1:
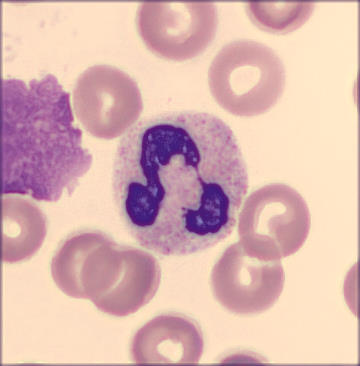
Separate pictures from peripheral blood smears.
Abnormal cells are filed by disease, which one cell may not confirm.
Neutrophil.
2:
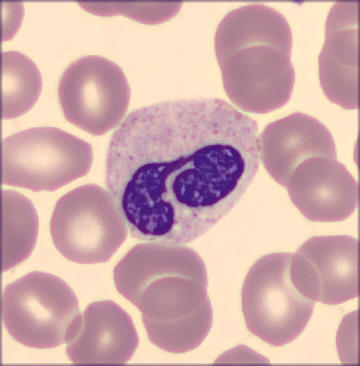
Neutrophil.
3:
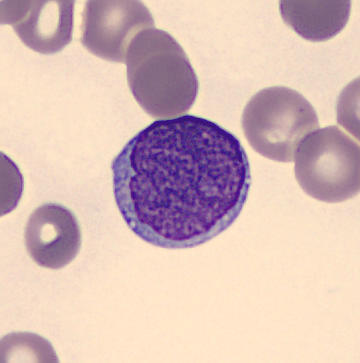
Lymphoblast.
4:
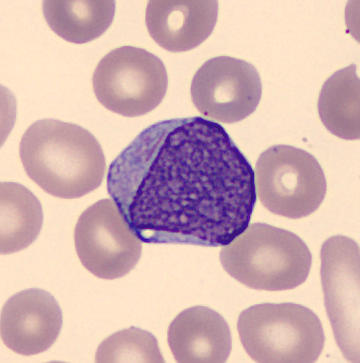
Myeloblast.
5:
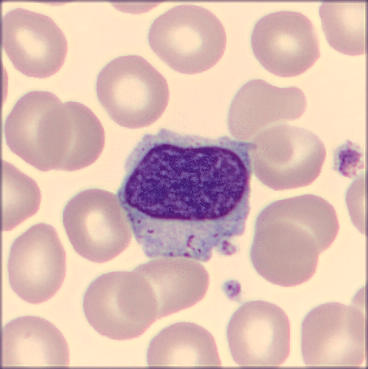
Large granular lymphocyte.
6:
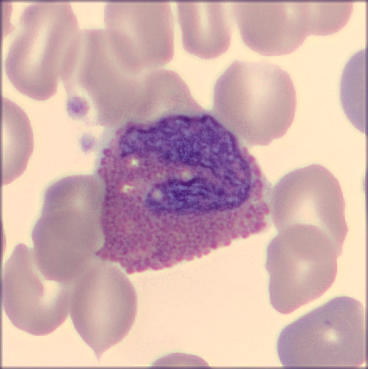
Eosinophil.
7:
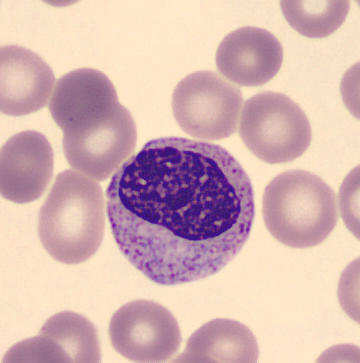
Myelocyte.
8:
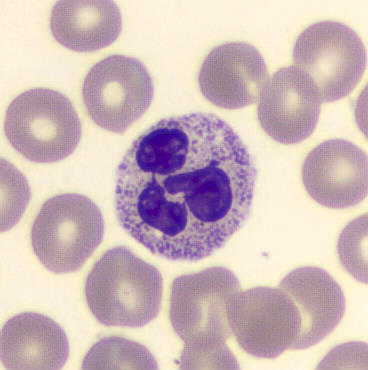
Neutrophil.